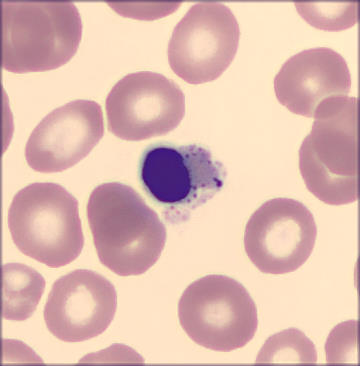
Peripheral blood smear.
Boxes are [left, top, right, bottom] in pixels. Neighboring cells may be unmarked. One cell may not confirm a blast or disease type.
Erythroblast: [138, 141, 224, 221]